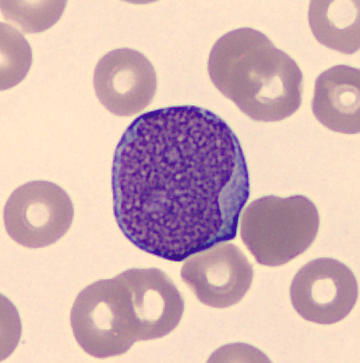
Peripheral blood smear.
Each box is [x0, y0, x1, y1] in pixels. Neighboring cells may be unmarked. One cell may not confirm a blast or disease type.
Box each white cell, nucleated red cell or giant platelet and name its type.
Myeloblast: [108, 105, 249, 261]